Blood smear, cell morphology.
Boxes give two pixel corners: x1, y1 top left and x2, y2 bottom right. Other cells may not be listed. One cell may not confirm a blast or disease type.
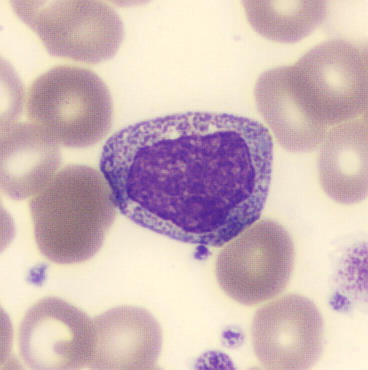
x1=99 y1=105 x2=273 y2=248: myelocyte